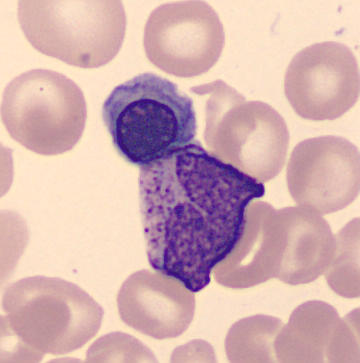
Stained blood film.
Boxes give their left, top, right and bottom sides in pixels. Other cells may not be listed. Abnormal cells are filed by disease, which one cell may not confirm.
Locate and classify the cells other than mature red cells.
Erythroblast: left=74, top=59, right=188, bottom=172
Metamyelocyte: left=136, top=141, right=262, bottom=291